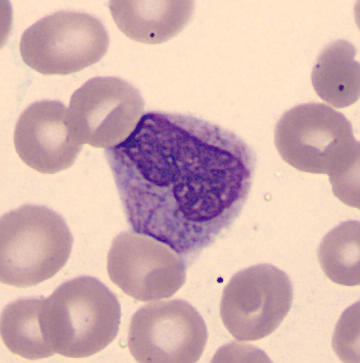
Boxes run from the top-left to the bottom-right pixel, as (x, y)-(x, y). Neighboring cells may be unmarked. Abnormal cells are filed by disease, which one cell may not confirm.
Blood smear, cell morphology.
(102, 108)-(254, 261): metamyelocyte